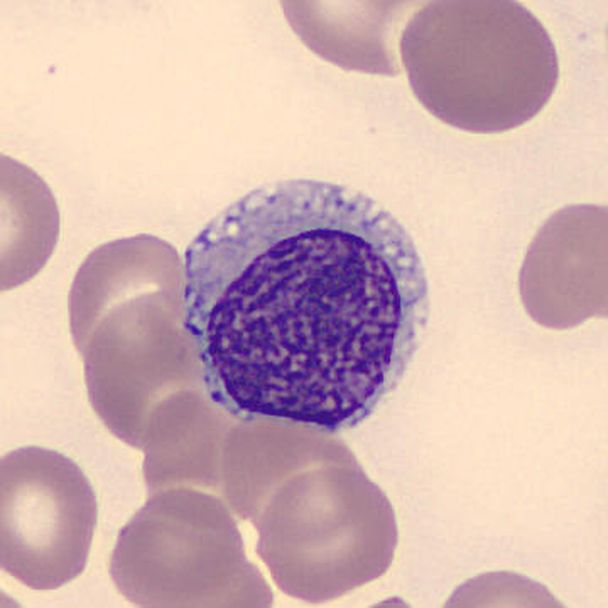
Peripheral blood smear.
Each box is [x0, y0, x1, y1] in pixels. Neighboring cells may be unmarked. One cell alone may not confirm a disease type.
Myeloblast: [180, 177, 432, 435]